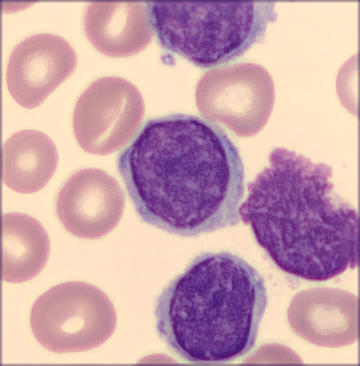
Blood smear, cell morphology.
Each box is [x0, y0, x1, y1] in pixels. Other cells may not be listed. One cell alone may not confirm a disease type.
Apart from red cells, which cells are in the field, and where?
Chronic lymphocytic leukemia cell: [119, 113, 245, 239]
Chronic lymphocytic leukemia cell: [141, 0, 264, 46]
Chronic lymphocytic leukemia cell: [154, 248, 268, 361]
Lysed cell: [245, 148, 347, 276]
4 cells are marked: chronic lymphocytic leukemia cell (3) and lysed cell (1).